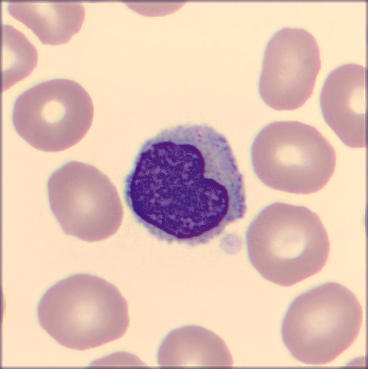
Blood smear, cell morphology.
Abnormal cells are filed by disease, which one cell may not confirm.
Lymphocyte.